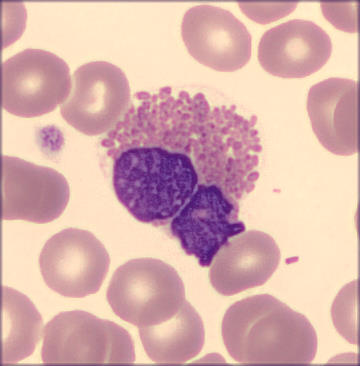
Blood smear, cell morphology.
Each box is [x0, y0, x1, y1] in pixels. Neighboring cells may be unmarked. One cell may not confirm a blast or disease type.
Lysed cell: [100, 81, 263, 269]